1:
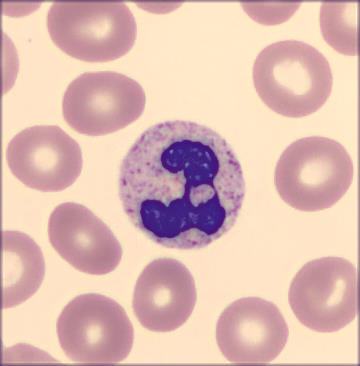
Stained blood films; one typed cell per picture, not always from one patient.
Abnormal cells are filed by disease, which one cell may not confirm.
Neutrophil.
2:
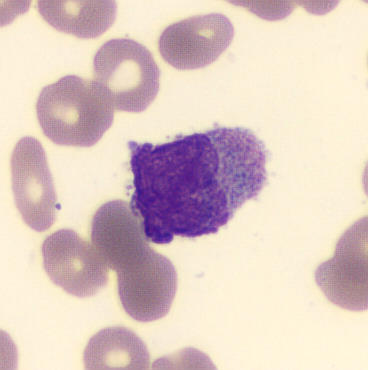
Acute promyelocytic leukemia (AML-M3) cell.
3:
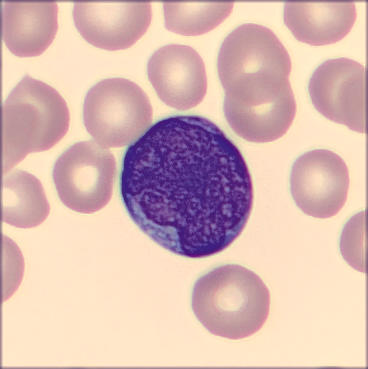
Lymphoblast.